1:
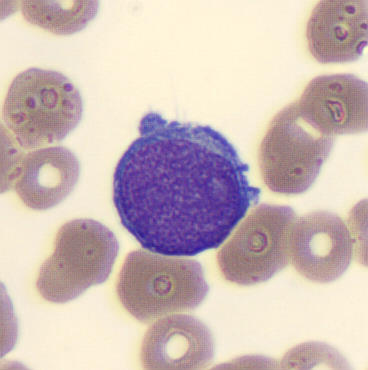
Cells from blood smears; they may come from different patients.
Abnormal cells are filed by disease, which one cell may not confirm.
Undifferentiated blast.
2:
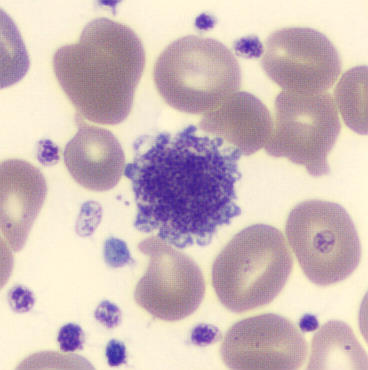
Giant platelet.
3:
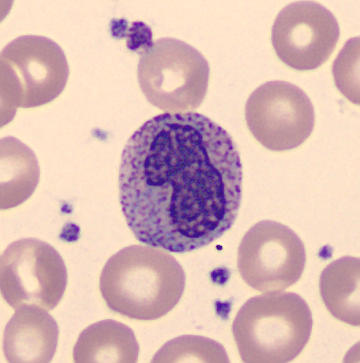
Metamyelocyte.
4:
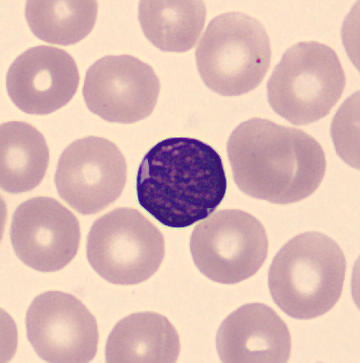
Follicular lymphoma cell.
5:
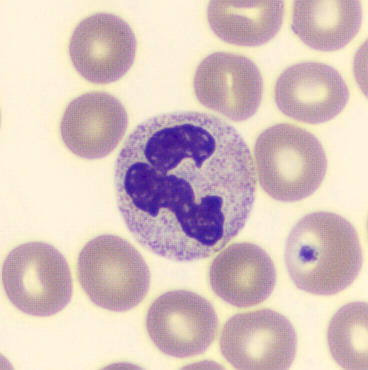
Neutrophil.
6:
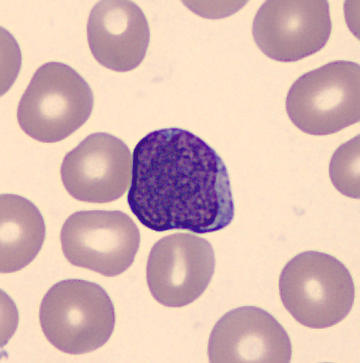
Lymphoblast.
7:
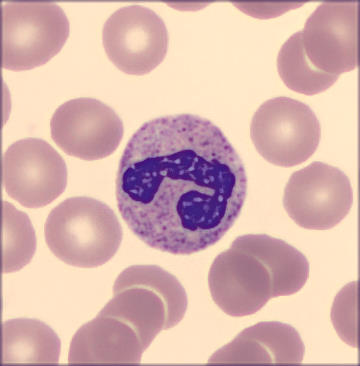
Neutrophil.
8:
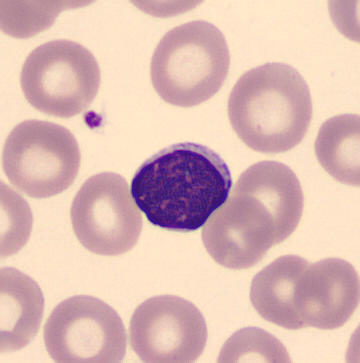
Chronic lymphocytic leukemia cell.